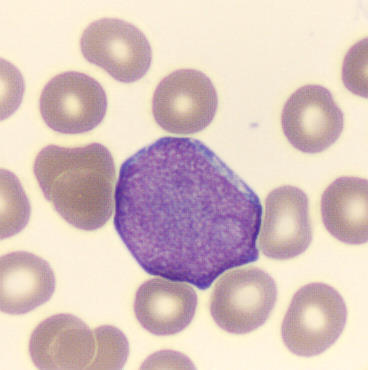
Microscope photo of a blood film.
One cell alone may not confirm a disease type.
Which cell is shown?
This is an undifferentiated blast.